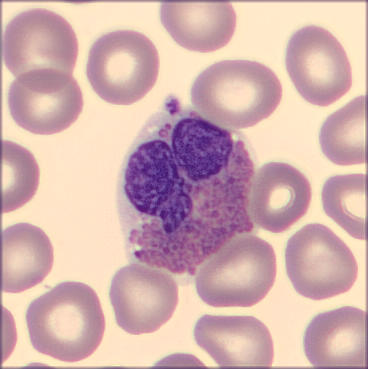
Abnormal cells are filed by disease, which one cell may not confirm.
Microscope photo of a blood film.
Cell type: eosinophil.